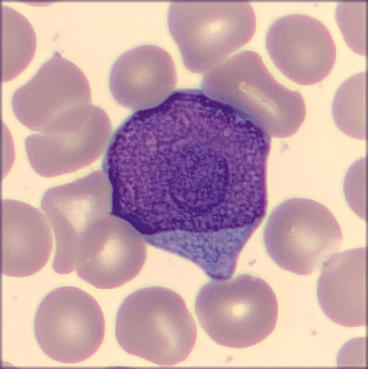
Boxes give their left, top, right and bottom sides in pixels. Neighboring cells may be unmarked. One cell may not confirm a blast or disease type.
Microscope photo of a blood film.
Myeloblast: left=102, top=85, right=272, bottom=279